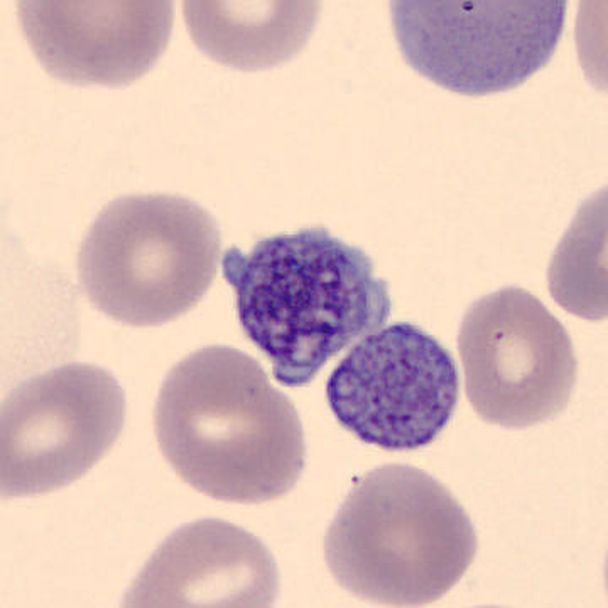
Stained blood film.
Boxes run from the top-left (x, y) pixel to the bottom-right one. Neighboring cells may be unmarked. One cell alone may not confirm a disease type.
Giant platelet: (226, 223) to (393, 386)
Giant platelet: (324, 318) to (459, 453)